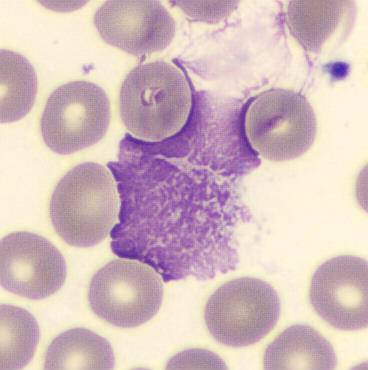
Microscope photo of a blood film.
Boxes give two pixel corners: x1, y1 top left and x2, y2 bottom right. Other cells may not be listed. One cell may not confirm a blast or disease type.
Lysed cell: x1=105 y1=110 x2=258 y2=283